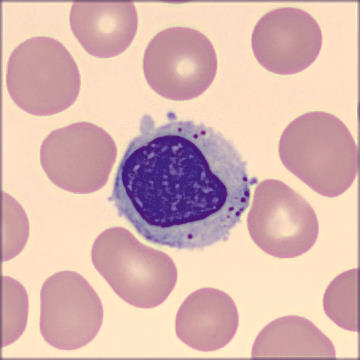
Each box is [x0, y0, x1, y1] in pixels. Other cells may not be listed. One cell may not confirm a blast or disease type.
Blood smear, cell morphology.
Large granular lymphocyte: [112, 117, 251, 254]